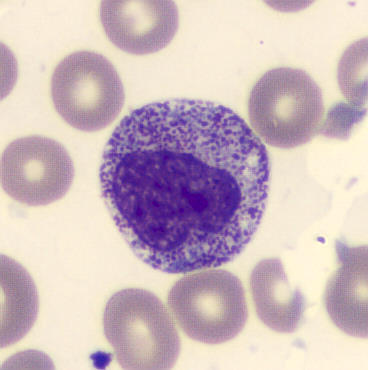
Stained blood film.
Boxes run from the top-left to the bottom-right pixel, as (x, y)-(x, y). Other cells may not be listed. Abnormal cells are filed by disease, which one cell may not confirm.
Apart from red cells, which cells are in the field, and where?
Myelocyte: (93, 94)-(273, 277)